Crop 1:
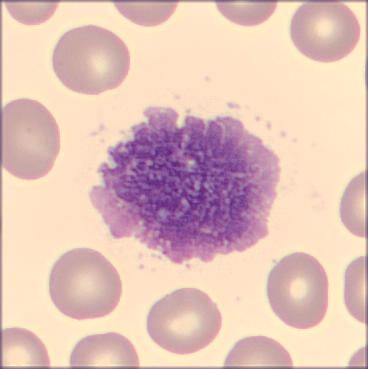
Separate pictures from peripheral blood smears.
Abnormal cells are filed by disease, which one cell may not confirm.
Lysed cell.
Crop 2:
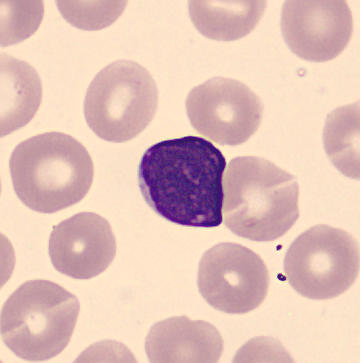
Follicular lymphoma cell.
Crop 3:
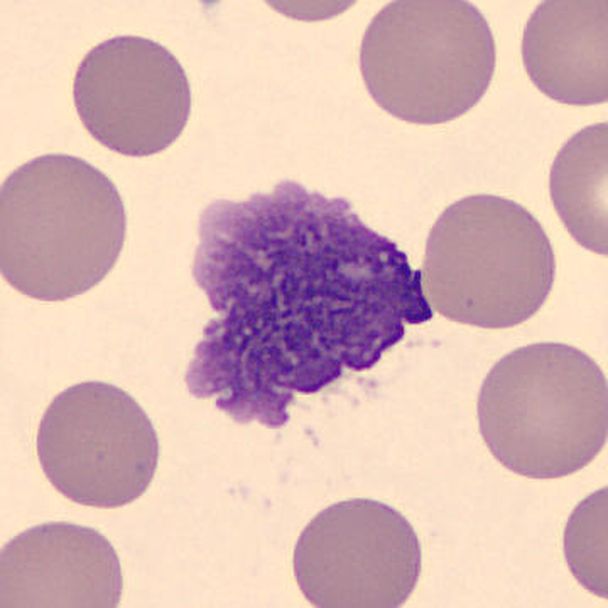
Lysed cell.
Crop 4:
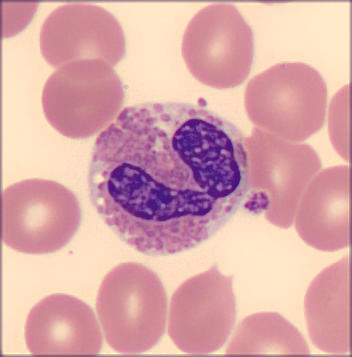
Eosinophil.
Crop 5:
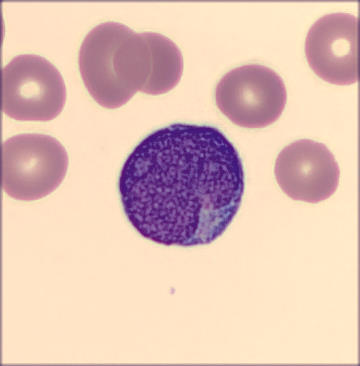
Lymphoblast.
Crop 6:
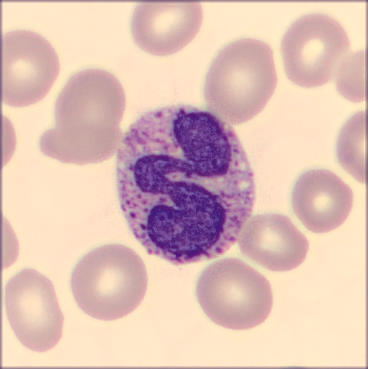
Basophil.